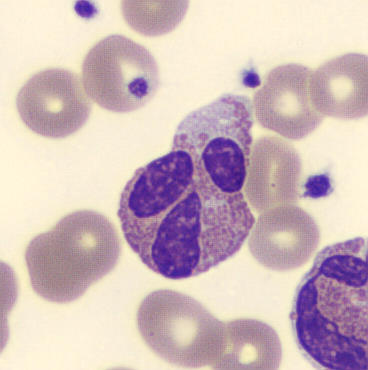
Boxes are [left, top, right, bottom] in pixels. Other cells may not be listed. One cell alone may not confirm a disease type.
Stained blood film.
Eosinophil: [117, 95, 258, 284]
Eosinophil: [289, 227, 364, 370]